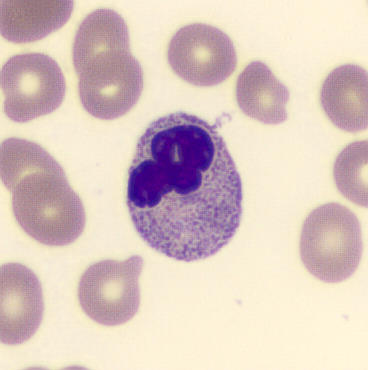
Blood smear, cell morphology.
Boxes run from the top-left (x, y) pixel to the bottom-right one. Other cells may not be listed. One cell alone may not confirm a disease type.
(124, 110) to (246, 263): neutrophil